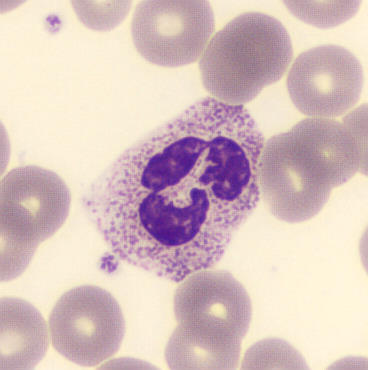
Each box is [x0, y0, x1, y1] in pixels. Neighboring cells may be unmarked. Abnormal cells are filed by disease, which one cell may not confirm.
Microscope photo of a blood film.
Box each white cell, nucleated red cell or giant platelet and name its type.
Neutrophil: [90, 97, 266, 284]